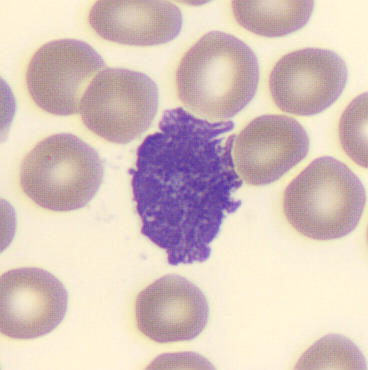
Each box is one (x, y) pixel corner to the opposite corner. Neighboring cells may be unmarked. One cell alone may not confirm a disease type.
Stained blood film.
Lysed cell: (127, 106) to (245, 267)